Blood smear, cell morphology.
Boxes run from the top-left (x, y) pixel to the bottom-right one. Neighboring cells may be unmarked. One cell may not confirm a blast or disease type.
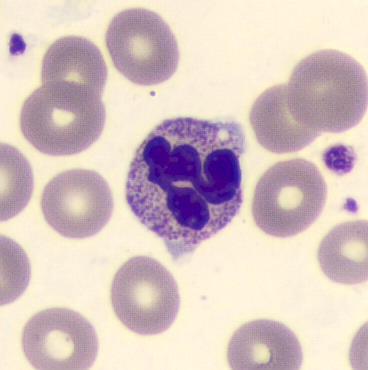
Neutrophil: (123, 115) to (248, 260)